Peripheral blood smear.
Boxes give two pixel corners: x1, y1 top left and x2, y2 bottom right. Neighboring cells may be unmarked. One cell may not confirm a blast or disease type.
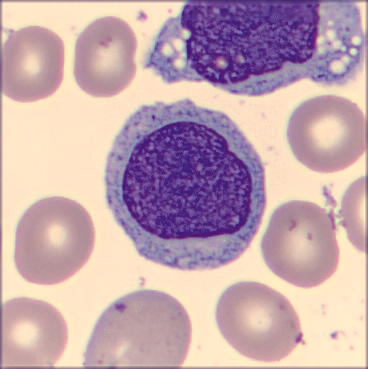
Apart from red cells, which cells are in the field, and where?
Monoblast: x1=102 y1=100 x2=269 y2=273
Monocyte: x1=161 y1=0 x2=340 y2=99